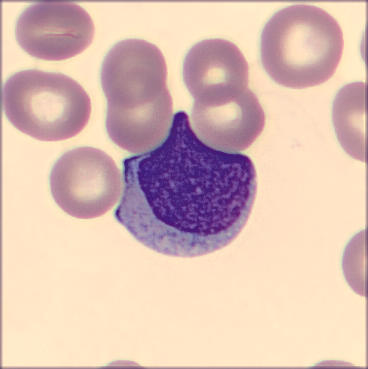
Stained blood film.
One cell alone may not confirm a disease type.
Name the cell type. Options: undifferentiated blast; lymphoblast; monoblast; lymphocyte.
This is an undifferentiated blast.